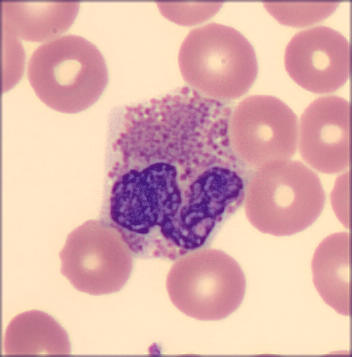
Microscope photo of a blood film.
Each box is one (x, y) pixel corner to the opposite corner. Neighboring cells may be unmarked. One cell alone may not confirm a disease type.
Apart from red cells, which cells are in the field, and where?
Eosinophil: (98, 84) to (246, 263)